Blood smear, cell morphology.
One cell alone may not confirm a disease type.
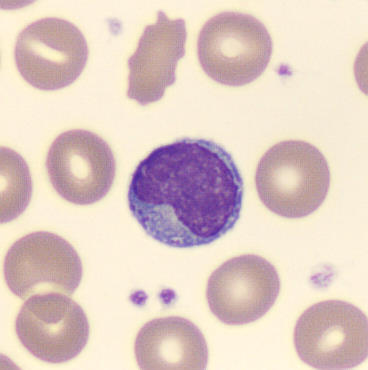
Classified as a large granular lymphocyte.